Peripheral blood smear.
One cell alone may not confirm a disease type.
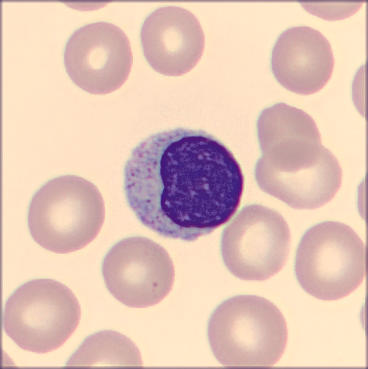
Cell type: large granular lymphocyte.